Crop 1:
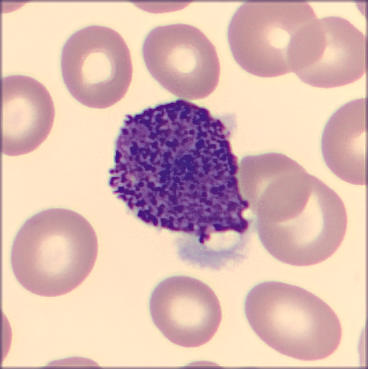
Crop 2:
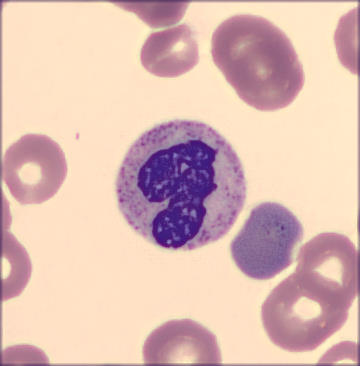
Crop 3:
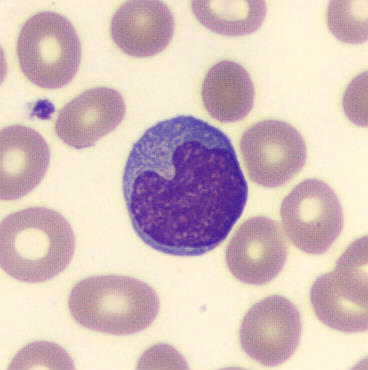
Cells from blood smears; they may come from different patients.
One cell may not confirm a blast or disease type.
Crop 1: basophil
Crop 2: neutrophil
Crop 3: hyperbasophilic/activated lymphocyte